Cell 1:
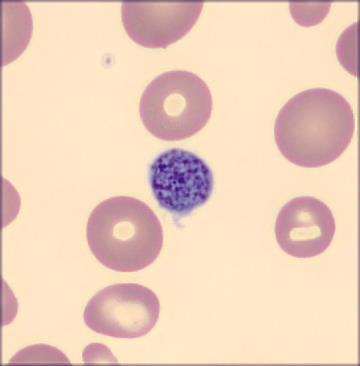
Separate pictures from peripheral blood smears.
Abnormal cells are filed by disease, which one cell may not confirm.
Giant platelet.
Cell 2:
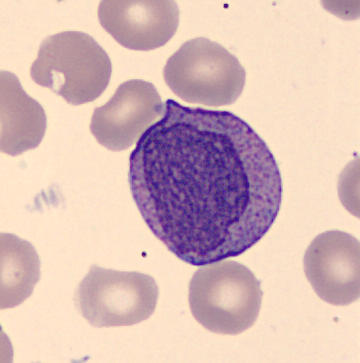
Acute promyelocytic leukemia (AML-M3) cell.
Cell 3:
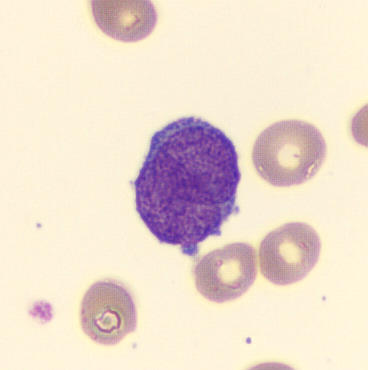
Acute promyelocytic leukemia (AML-M3) cell.
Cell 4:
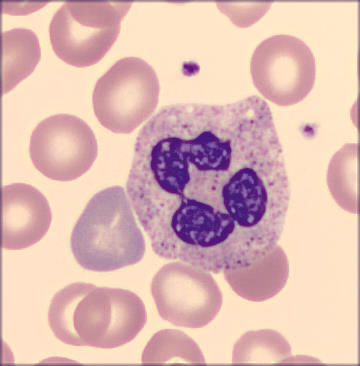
Neutrophil.